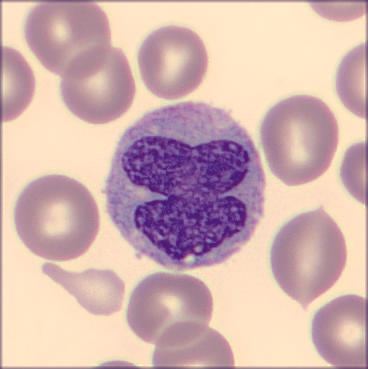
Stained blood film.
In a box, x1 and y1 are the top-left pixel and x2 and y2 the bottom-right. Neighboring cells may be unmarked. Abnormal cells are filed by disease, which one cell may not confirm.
Monocyte: x1=103 y1=101 x2=268 y2=272